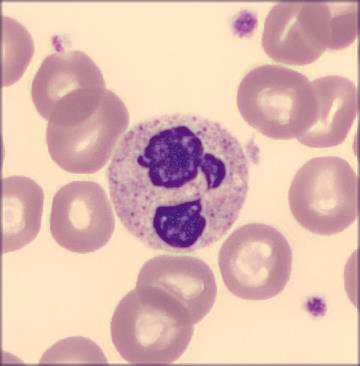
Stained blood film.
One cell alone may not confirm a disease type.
Cell type: neutrophil.